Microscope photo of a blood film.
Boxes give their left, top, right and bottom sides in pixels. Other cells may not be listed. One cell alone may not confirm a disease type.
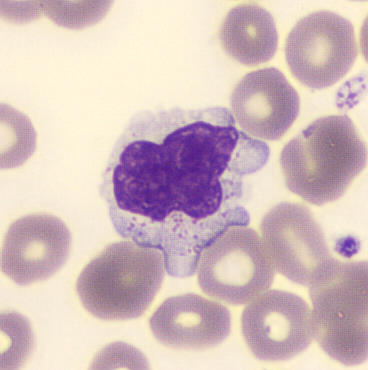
Large granular lymphocyte: left=98, top=102, right=265, bottom=278